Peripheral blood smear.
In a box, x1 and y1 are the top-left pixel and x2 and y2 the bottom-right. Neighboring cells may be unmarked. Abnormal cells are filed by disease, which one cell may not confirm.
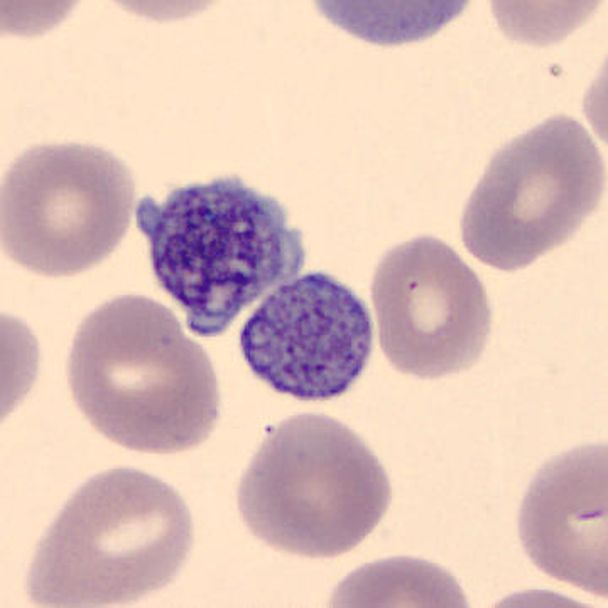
Giant platelet: x1=139 y1=174 x2=303 y2=337